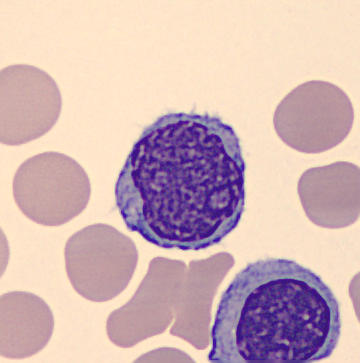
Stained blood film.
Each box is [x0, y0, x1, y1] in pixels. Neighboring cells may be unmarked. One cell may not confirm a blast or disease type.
[112, 106, 249, 254]: mantle cell lymphoma cell
[192, 268, 332, 363]: mantle cell lymphoma cell